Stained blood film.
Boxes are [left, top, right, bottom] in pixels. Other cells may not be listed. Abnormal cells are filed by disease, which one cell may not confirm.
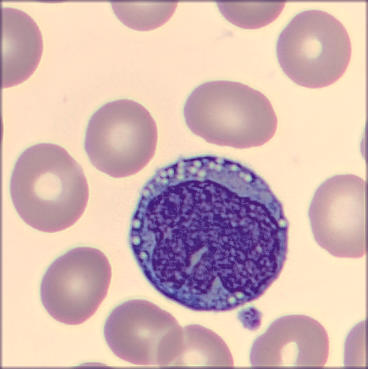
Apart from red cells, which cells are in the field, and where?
Monocyte: [125, 150, 290, 313]